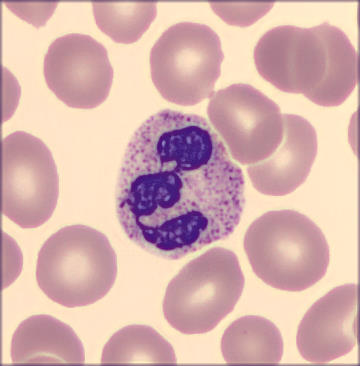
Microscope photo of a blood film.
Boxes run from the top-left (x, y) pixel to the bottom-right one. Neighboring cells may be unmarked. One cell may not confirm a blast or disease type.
Neutrophil: (112, 107) to (245, 262)